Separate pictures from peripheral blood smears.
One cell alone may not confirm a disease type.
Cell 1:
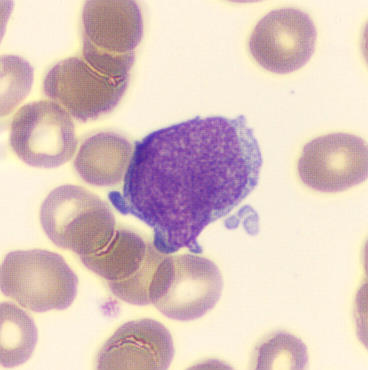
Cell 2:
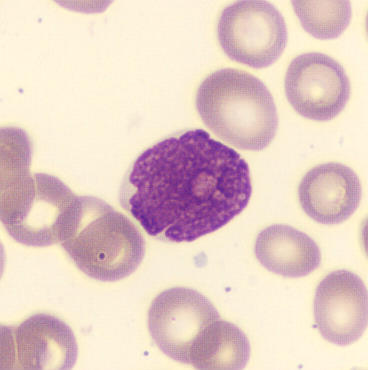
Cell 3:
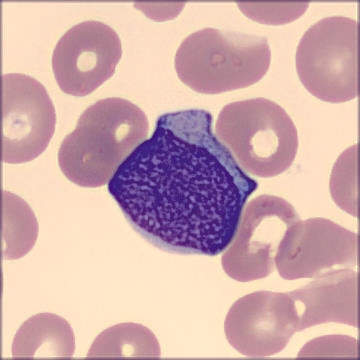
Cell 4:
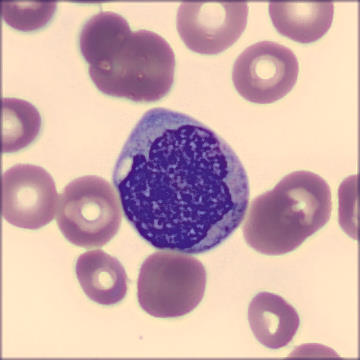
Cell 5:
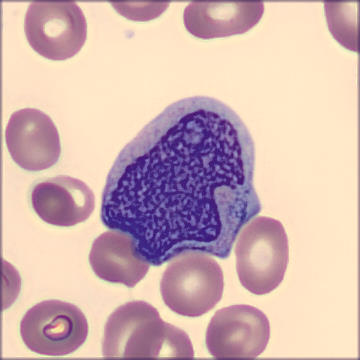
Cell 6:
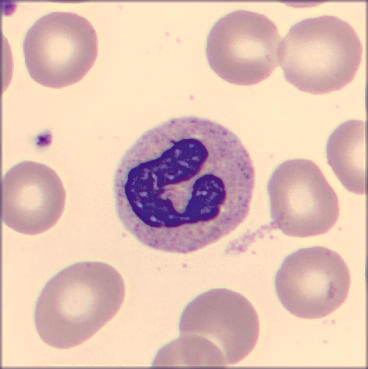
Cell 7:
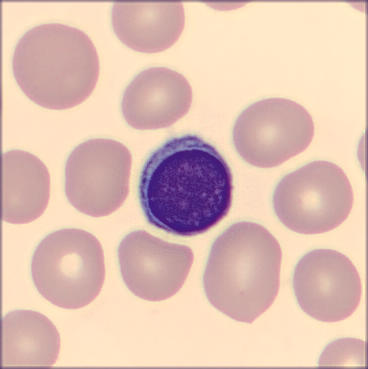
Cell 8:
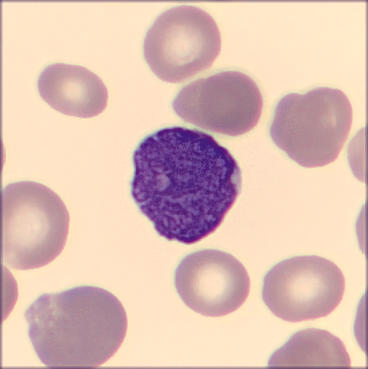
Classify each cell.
Cell 1: acute promyelocytic leukemia (AML-M3) cell
Cell 2: lymphoblast
Cell 3: undifferentiated blast
Cell 4: acute promyelocytic leukemia (AML-M3) cell
Cell 5: acute promyelocytic leukemia (AML-M3) cell
Cell 6: neutrophil
Cell 7: chronic lymphocytic leukemia cell
Cell 8: lymphoblast